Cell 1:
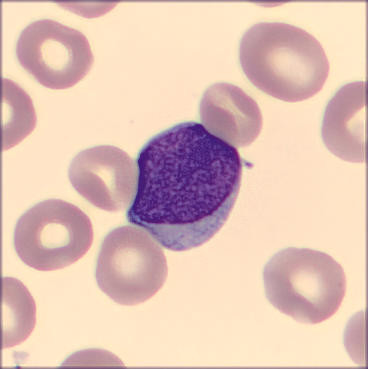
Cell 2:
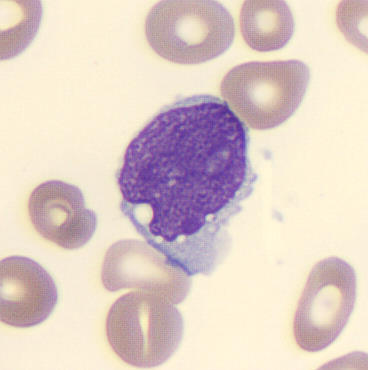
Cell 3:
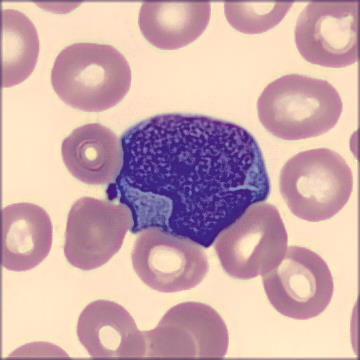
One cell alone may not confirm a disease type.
Stained blood films; one typed cell per picture, not always from one patient.
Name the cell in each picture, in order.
Cell 1: undifferentiated blast
Cell 2: mantle cell lymphoma cell
Cell 3: myeloblast